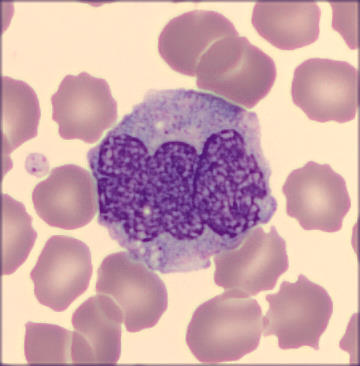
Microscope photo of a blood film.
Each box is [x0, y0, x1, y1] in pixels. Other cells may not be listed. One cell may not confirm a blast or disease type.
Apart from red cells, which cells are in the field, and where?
Monocyte: [86, 86, 275, 275]